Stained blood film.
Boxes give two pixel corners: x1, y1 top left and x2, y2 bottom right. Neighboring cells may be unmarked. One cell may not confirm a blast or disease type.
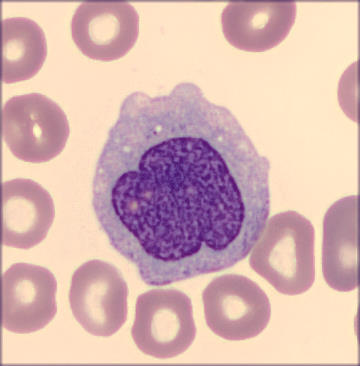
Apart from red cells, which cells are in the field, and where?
Monocyte: x1=89 y1=84 x2=267 y2=288